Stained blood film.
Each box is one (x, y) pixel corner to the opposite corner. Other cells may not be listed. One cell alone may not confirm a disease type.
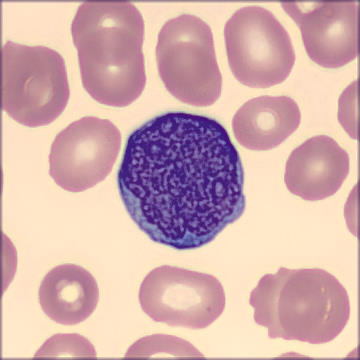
(115, 108) to (249, 253): undifferentiated blast